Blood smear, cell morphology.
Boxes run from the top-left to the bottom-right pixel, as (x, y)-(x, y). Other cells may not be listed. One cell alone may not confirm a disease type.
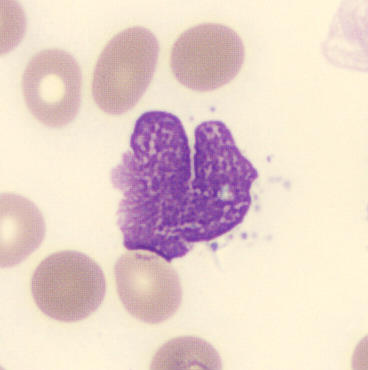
Lysed cell: (93, 77)-(272, 262)